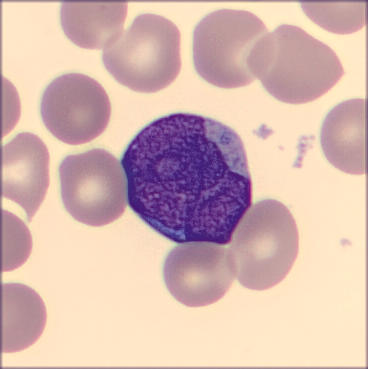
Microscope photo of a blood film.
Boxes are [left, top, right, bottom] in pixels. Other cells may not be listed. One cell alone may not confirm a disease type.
Myeloblast: [119, 108, 253, 244]